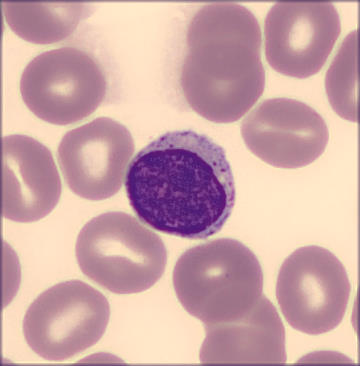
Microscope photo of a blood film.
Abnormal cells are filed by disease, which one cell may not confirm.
Cell type: large granular lymphocyte.